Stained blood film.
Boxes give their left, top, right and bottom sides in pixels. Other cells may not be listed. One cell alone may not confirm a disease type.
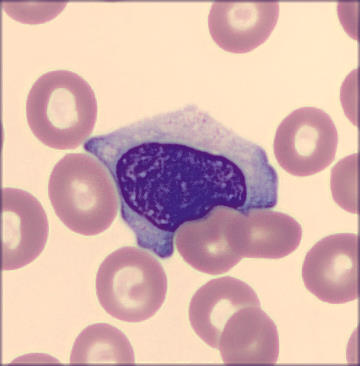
Hyperbasophilic/activated lymphocyte: left=83, top=103, right=273, bottom=260